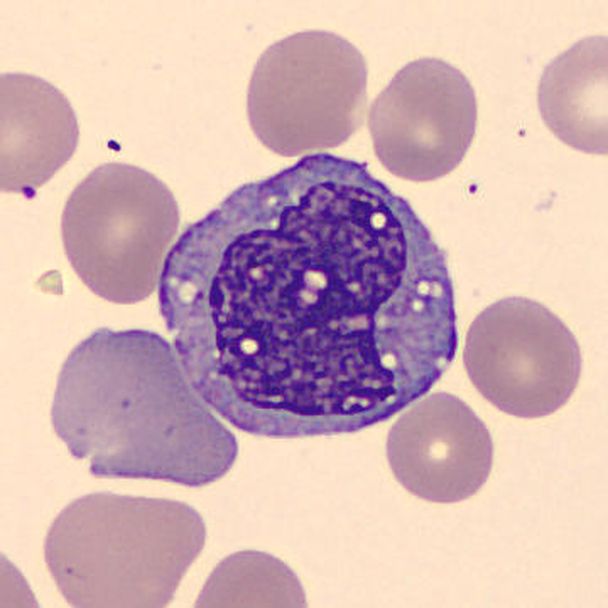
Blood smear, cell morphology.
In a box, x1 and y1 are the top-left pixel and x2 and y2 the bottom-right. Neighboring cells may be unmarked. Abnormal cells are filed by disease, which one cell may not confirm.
x1=157 y1=148 x2=461 y2=443: monoblast